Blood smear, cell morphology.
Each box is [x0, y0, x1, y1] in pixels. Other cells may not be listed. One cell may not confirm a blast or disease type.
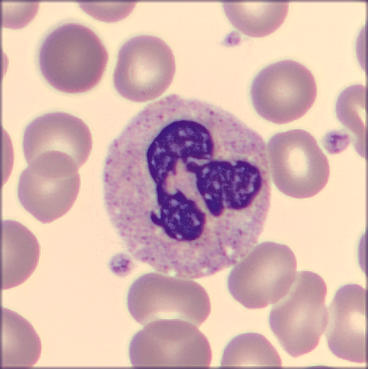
Neutrophil: [98, 92, 273, 280]